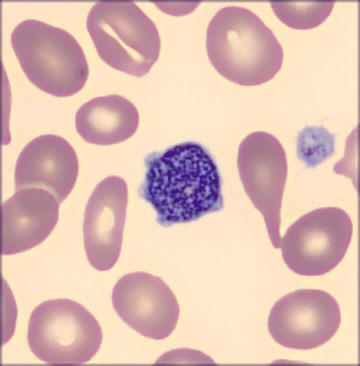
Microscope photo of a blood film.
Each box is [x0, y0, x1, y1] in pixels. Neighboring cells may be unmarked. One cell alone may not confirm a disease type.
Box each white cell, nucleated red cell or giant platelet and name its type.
Giant platelet: [139, 139, 224, 226]